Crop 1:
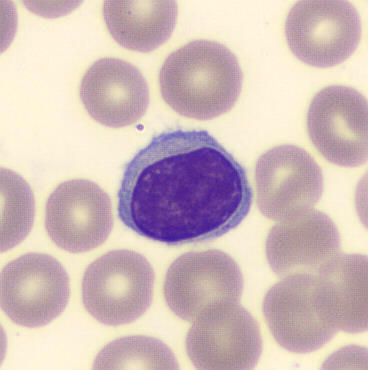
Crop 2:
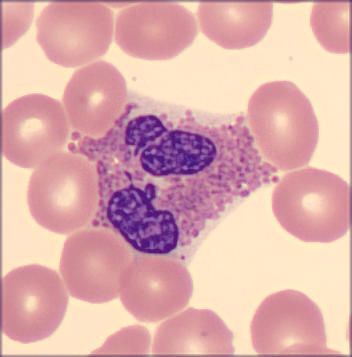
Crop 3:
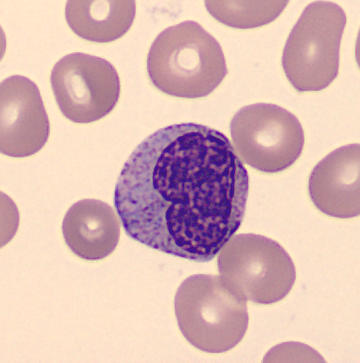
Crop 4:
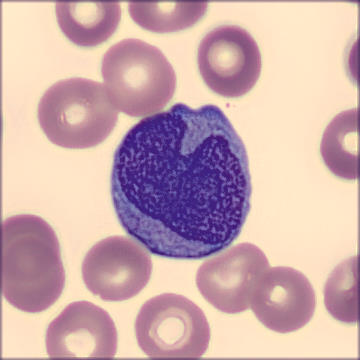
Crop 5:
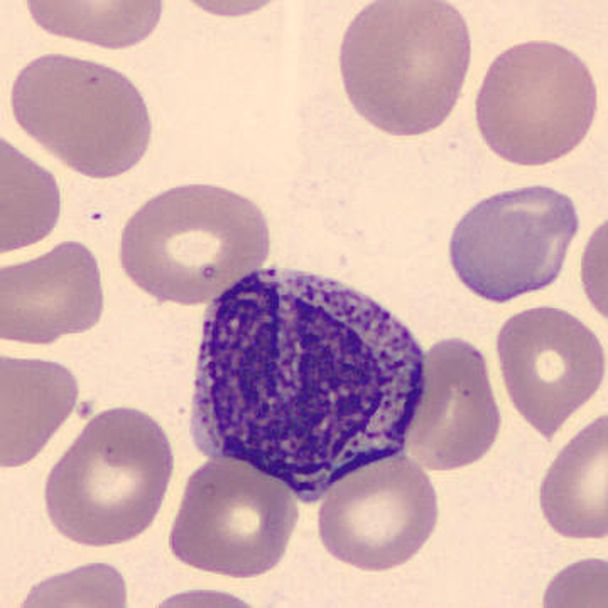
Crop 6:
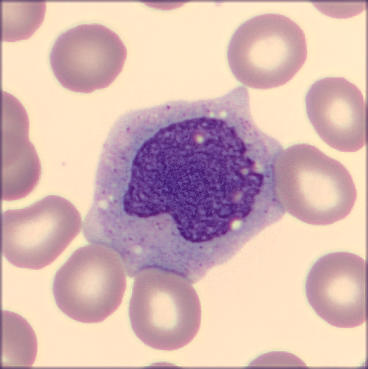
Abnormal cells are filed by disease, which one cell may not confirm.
Cells from blood smears; they may come from different patients.
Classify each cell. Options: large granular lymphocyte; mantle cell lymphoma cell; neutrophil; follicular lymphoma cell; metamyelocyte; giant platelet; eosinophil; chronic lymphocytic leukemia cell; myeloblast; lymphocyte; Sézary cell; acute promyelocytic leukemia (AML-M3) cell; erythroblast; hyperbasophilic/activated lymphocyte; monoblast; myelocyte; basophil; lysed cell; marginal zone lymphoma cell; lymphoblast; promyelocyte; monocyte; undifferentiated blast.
Crop 1: lymphocyte
Crop 2: eosinophil
Crop 3: metamyelocyte
Crop 4: acute promyelocytic leukemia (AML-M3) cell
Crop 5: myelocyte
Crop 6: monocyte